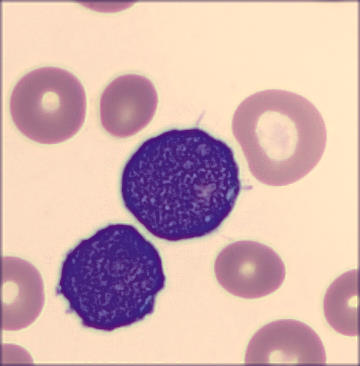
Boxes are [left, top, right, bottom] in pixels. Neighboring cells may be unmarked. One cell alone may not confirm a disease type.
Blood smear, cell morphology.
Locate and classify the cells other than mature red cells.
Lymphoblast: [54, 222, 167, 332]
Lymphoblast: [118, 126, 241, 241]